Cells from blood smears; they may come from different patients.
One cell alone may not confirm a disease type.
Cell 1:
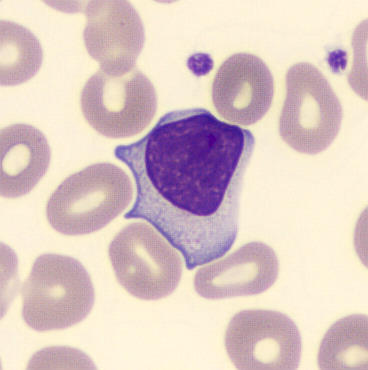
Hyperbasophilic/activated lymphocyte.
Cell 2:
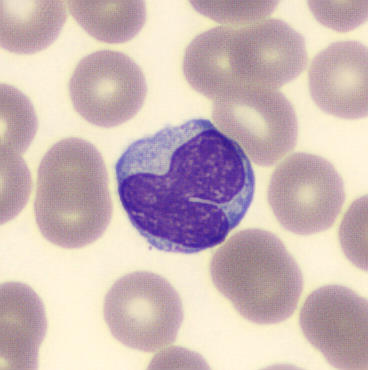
Hyperbasophilic/activated lymphocyte.
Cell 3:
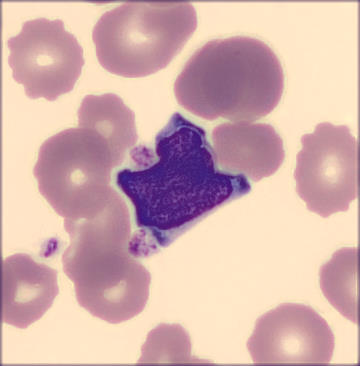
Follicular lymphoma cell.
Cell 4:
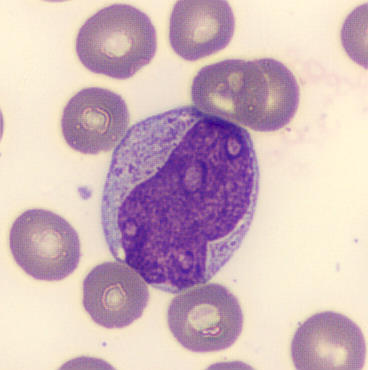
Monoblast.